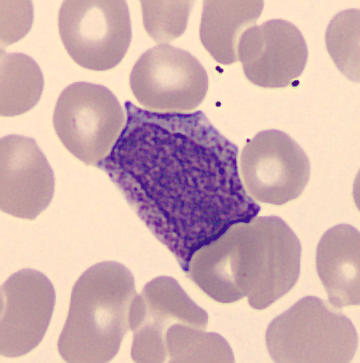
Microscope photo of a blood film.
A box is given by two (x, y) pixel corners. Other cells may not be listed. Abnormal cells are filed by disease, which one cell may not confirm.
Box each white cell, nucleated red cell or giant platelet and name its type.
Myelocyte: (97, 103)-(256, 268)